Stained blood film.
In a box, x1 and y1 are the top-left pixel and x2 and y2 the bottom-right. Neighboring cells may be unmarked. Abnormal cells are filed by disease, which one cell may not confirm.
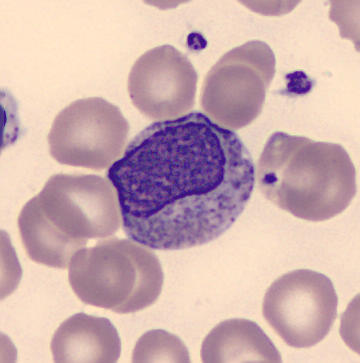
Myelocyte: x1=108 y1=108 x2=255 y2=251